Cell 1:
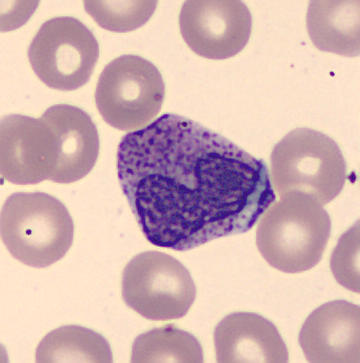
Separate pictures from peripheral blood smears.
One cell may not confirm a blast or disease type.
Metamyelocyte.
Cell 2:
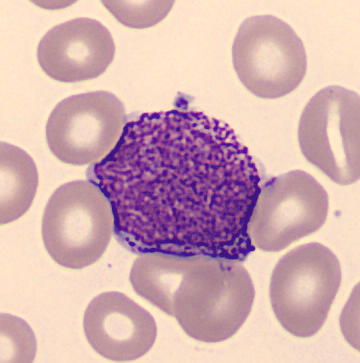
Myelocyte.